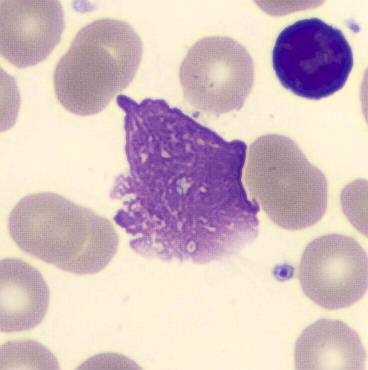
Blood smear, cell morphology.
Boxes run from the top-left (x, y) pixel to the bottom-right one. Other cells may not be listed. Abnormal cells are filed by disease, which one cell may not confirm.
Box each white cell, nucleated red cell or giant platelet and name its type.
Lysed cell: (108, 95) to (259, 266)
Lymphocyte: (258, 14) to (355, 96)